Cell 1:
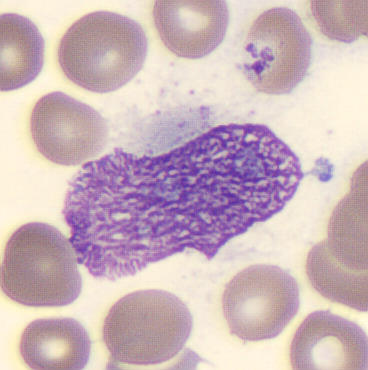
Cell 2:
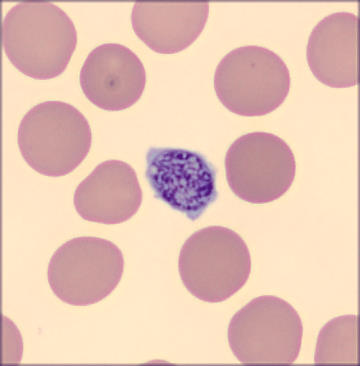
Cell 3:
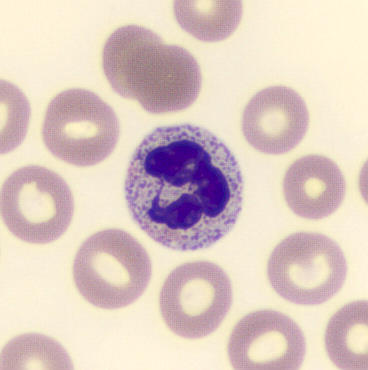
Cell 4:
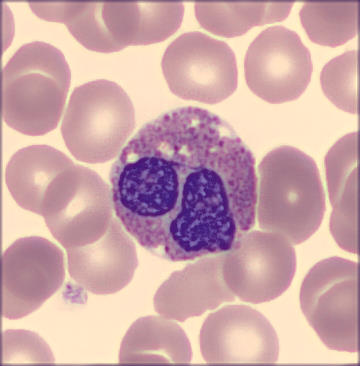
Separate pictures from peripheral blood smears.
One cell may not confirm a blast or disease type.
Cell 1: lysed cell
Cell 2: giant platelet
Cell 3: neutrophil
Cell 4: eosinophil